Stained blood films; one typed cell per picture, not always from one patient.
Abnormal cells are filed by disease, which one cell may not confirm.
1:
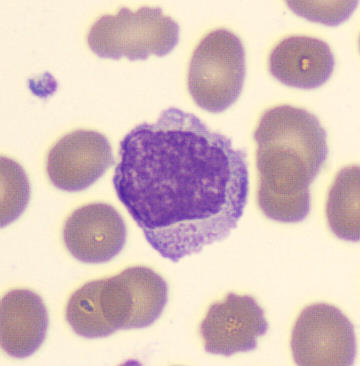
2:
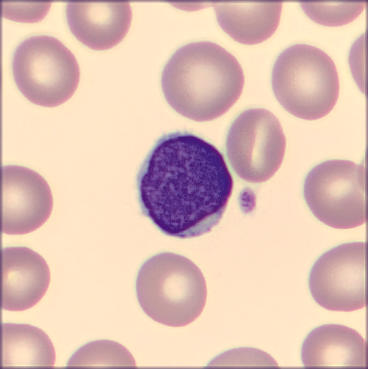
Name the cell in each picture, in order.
1: lymphocyte
2: follicular lymphoma cell